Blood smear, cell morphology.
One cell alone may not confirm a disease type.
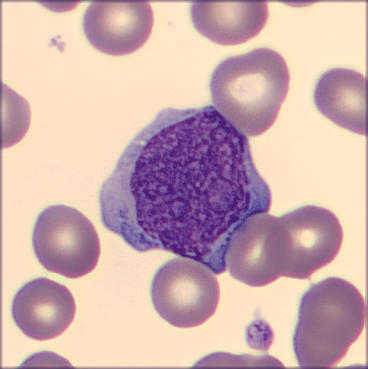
Lymphoblast.